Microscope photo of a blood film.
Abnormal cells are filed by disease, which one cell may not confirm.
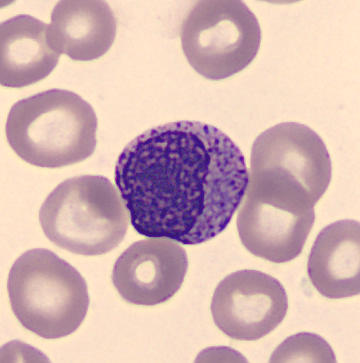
Classified as a myelocyte.